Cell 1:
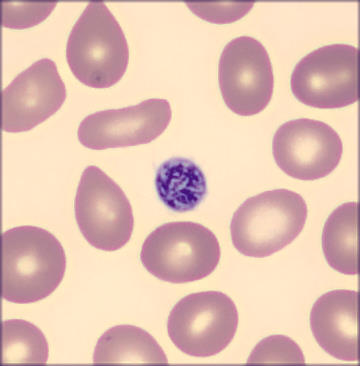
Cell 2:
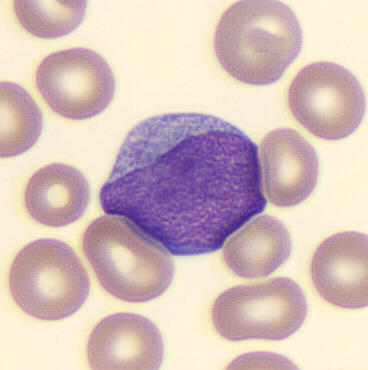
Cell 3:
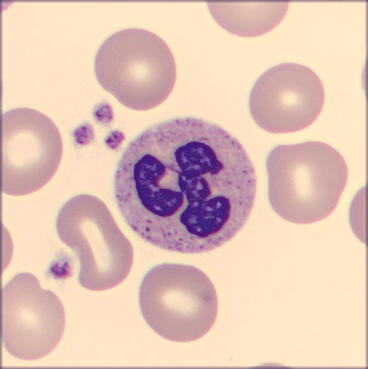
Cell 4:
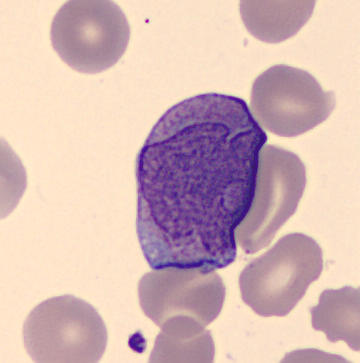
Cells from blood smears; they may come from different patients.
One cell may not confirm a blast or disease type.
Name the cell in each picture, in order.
Cell 1: giant platelet
Cell 2: myeloblast
Cell 3: neutrophil
Cell 4: acute promyelocytic leukemia (AML-M3) cell